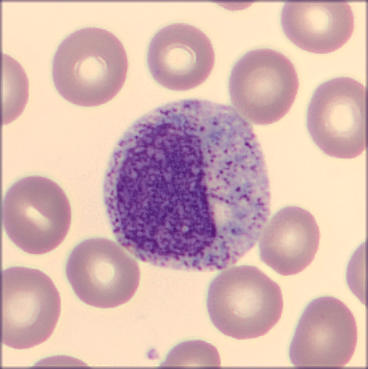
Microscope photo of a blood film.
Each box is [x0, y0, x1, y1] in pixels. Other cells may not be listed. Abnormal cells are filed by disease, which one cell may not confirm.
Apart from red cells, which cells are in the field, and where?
Myelocyte: [99, 98, 273, 273]